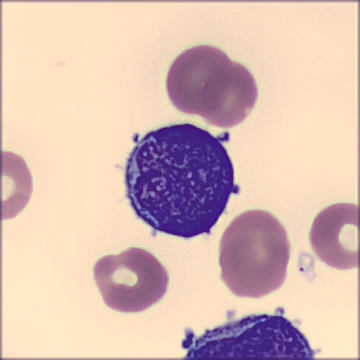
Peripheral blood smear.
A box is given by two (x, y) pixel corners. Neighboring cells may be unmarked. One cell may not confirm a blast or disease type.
(124, 121)-(236, 242): undifferentiated blast